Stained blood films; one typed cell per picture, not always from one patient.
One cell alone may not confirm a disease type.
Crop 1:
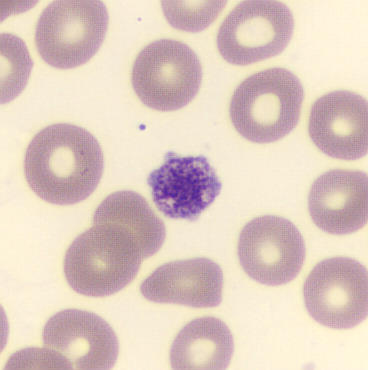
Giant platelet.
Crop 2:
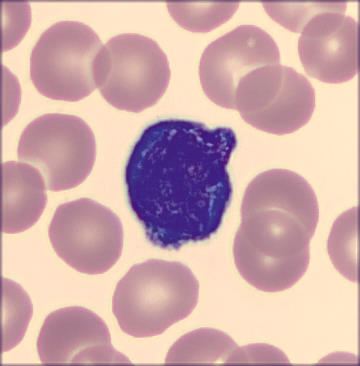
Hyperbasophilic/activated lymphocyte.
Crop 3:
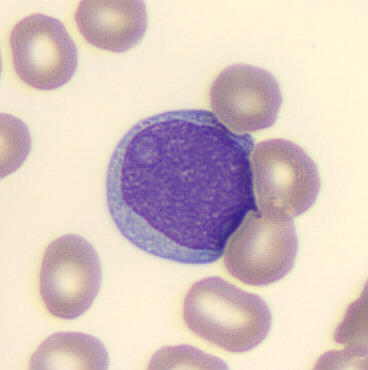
Myeloblast.
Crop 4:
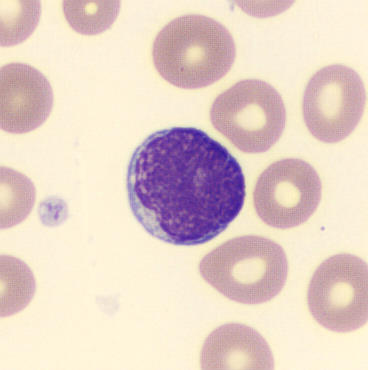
Mantle cell lymphoma cell.
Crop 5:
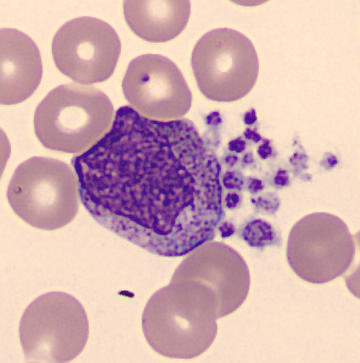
Promyelocyte.
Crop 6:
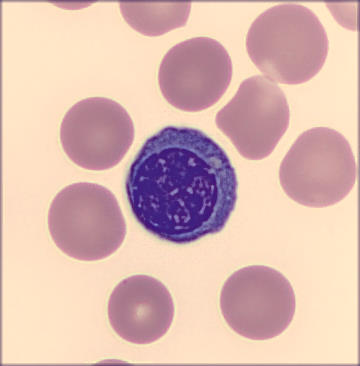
Erythroblast.
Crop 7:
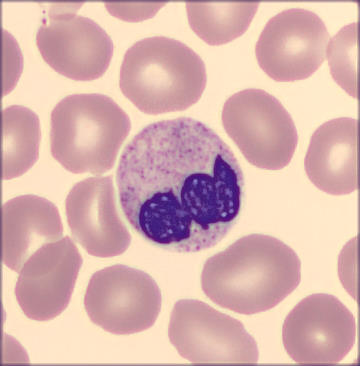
Neutrophil.
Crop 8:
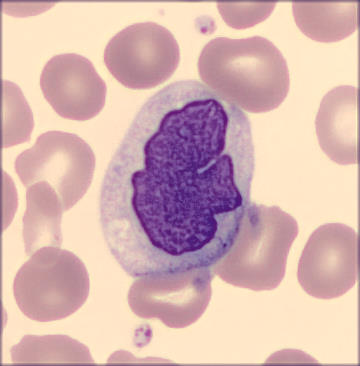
Monocyte.